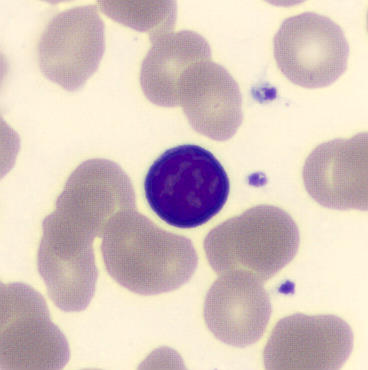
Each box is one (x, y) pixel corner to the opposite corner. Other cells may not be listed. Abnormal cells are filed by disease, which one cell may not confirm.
Stained blood film.
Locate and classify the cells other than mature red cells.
Chronic lymphocytic leukemia cell: (140, 141) to (232, 229)